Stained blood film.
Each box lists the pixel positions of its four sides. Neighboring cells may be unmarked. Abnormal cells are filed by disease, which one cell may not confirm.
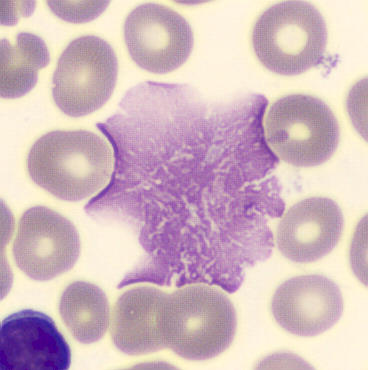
Lysed cell: left=92, top=94, right=282, bottom=293